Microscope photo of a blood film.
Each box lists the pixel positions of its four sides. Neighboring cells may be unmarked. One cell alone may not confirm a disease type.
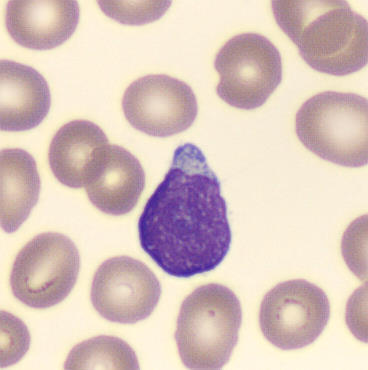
left=135, top=140, right=235, bottom=280: lymphoblast